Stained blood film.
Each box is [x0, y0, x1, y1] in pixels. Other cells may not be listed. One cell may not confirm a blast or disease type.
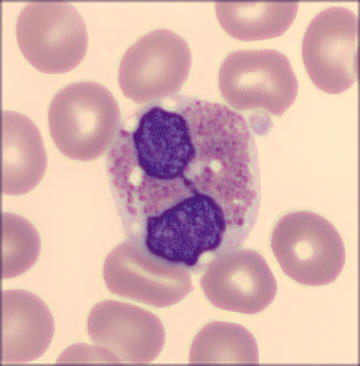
[105, 94, 260, 275]: eosinophil